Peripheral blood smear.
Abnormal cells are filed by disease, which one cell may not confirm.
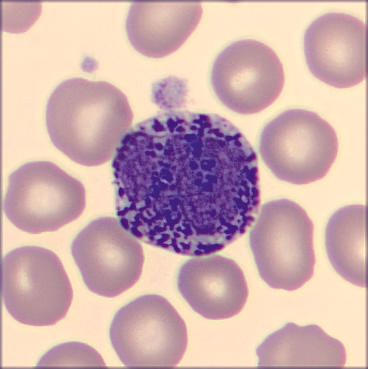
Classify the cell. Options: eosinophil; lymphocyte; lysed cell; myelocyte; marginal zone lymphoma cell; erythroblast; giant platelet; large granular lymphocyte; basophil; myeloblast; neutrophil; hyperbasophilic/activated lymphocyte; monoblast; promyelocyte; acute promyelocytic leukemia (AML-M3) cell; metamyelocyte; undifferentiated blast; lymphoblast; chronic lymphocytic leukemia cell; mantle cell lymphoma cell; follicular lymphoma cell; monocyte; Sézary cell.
This is a basophil.